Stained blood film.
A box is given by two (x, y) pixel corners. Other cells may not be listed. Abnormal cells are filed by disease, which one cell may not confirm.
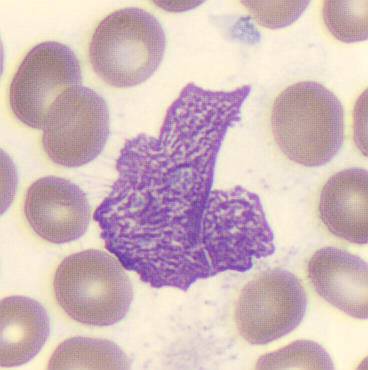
Lysed cell: (94, 82)-(276, 295)